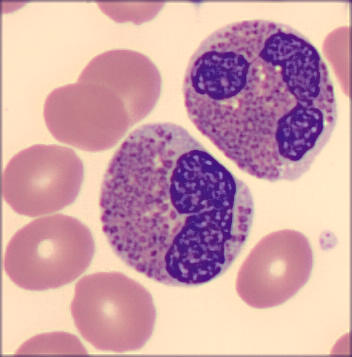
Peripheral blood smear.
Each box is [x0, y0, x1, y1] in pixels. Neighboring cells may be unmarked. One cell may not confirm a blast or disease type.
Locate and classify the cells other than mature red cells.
Eosinophil: [96, 120, 253, 287]
Eosinophil: [181, 17, 339, 181]